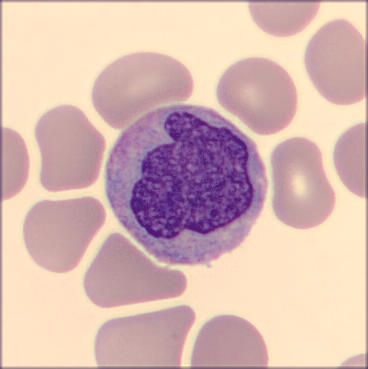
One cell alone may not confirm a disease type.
Blood smear, cell morphology.
Cell type: monocyte.